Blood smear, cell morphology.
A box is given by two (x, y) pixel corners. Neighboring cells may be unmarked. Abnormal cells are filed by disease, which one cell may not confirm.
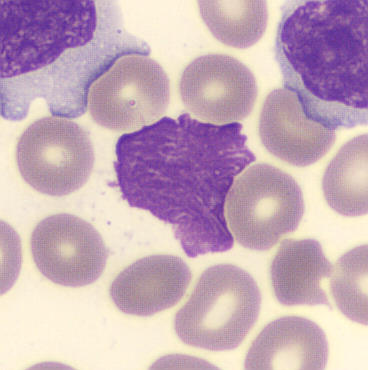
Lysed cell: (112, 110)-(253, 257)
Chronic lymphocytic leukemia cell: (261, 7)-(368, 111)